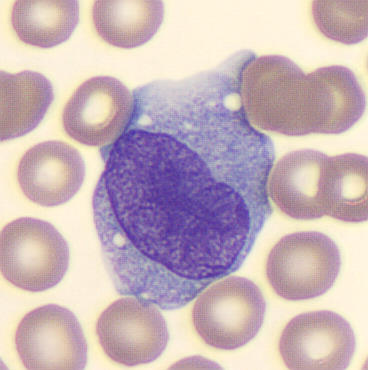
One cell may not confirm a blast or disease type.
Peripheral blood smear.
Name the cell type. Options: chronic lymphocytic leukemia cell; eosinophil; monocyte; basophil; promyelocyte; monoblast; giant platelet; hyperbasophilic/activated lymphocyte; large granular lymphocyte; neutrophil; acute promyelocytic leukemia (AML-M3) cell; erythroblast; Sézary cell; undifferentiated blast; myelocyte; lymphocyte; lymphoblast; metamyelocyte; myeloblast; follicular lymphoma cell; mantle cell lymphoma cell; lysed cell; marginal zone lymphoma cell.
Monoblast.